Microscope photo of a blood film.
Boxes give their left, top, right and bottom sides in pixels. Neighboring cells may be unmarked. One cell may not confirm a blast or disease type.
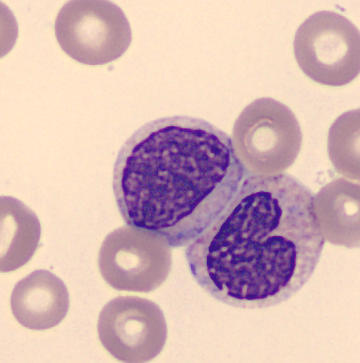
Metamyelocyte: left=112, top=112, right=241, bottom=247